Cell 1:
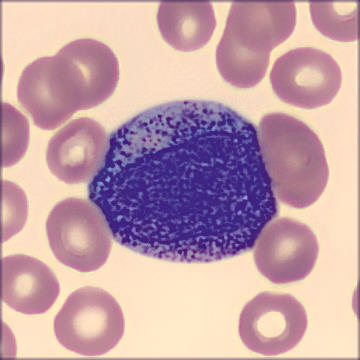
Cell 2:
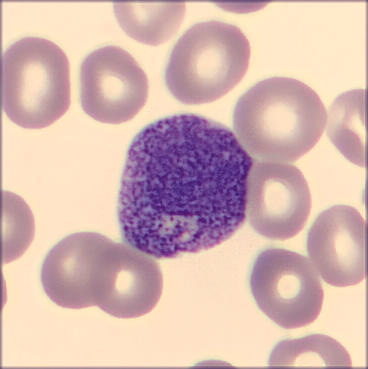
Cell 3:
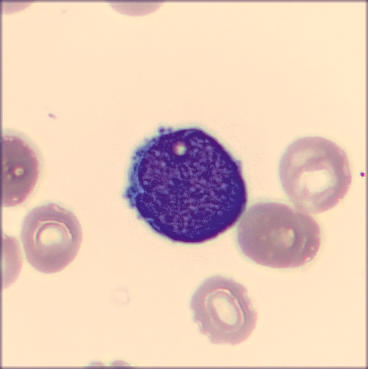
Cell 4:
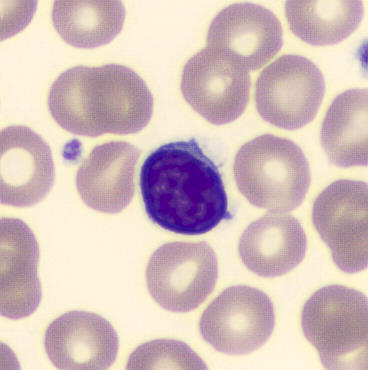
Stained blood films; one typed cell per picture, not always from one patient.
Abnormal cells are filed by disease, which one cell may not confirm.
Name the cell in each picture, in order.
Cell 1: promyelocyte
Cell 2: myelocyte
Cell 3: lymphoblast
Cell 4: marginal zone lymphoma cell